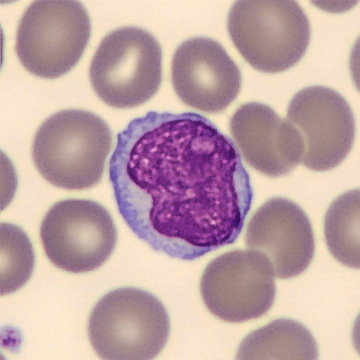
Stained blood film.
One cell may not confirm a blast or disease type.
This is a follicular lymphoma cell.